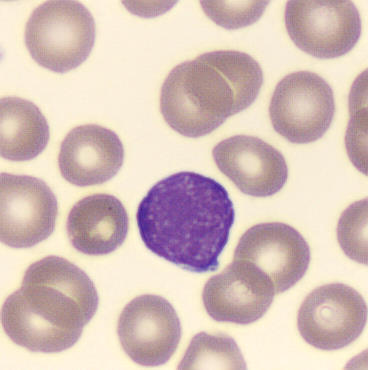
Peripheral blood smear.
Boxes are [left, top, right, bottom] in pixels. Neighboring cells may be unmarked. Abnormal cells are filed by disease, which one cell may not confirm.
[135, 167, 236, 275]: lymphoblast